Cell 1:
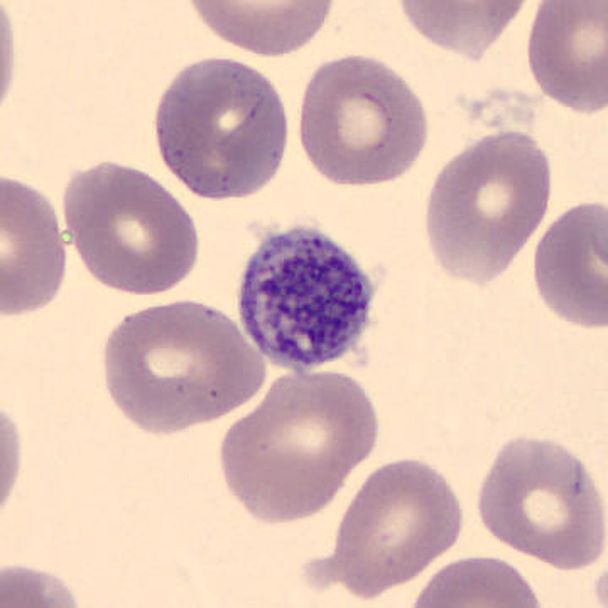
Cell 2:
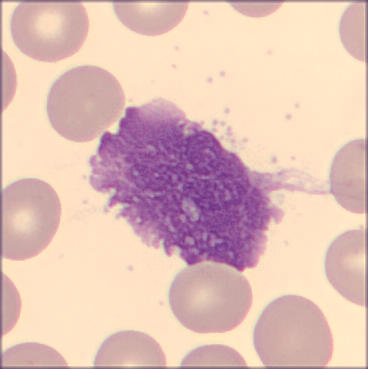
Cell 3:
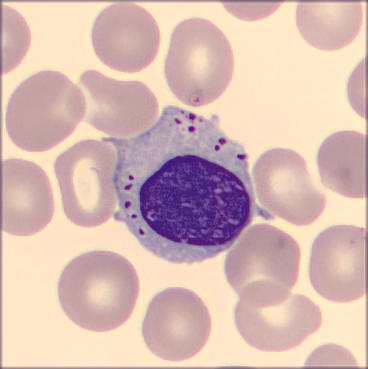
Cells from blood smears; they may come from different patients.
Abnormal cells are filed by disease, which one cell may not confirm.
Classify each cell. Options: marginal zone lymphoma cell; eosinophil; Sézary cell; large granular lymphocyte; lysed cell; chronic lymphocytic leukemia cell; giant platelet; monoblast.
Cell 1: giant platelet
Cell 2: lysed cell
Cell 3: large granular lymphocyte